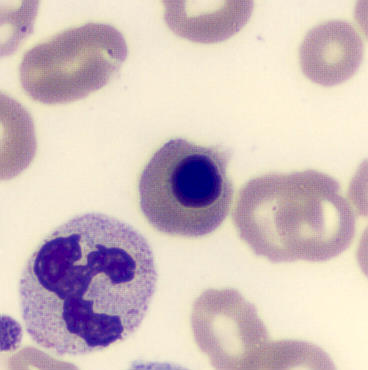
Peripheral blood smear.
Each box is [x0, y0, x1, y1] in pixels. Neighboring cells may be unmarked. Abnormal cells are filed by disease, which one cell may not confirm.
[137, 136, 233, 240]: erythroblast